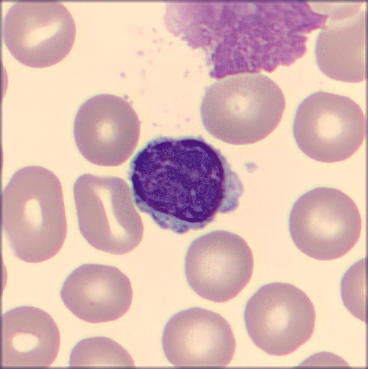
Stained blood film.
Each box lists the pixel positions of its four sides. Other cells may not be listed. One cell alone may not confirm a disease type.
left=128, top=134, right=241, bottom=234: chronic lymphocytic leukemia cell
left=139, top=0, right=340, bottom=85: lysed cell